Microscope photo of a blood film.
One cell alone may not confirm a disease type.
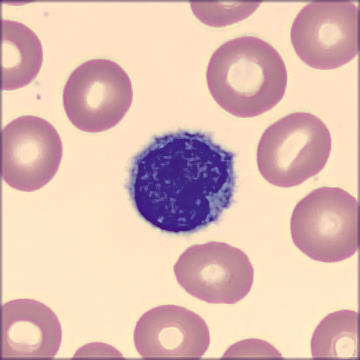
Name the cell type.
The cell is a chronic lymphocytic leukemia cell.